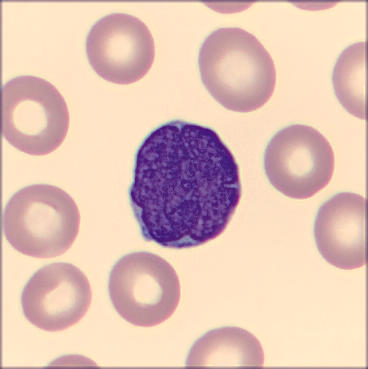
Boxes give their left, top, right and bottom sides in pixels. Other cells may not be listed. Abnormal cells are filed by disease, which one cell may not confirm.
Peripheral blood smear.
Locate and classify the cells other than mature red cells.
Lymphoblast: left=127, top=117, right=242, bottom=249